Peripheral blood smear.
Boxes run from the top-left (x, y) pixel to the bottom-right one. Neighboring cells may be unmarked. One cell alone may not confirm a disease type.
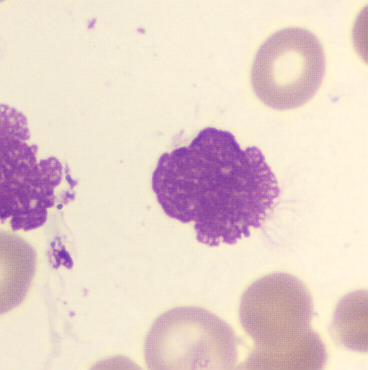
Lysed cell: (149, 122) to (283, 248)